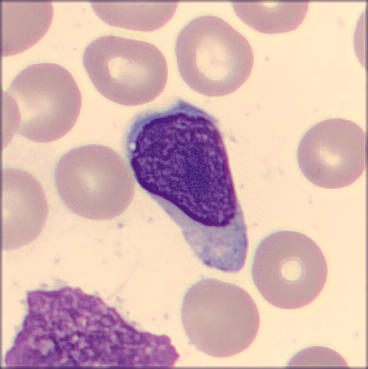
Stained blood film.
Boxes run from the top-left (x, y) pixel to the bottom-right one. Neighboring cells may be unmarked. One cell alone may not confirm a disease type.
Lysed cell: (3, 283) to (187, 360)
Chronic lymphocytic leukemia cell: (124, 100) to (249, 273)